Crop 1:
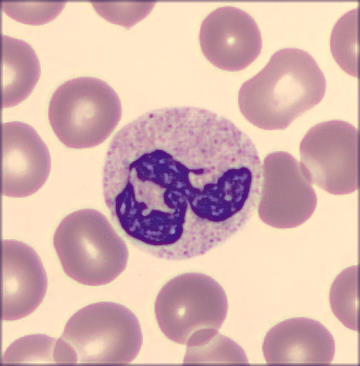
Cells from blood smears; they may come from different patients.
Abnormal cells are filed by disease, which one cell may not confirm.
Neutrophil.
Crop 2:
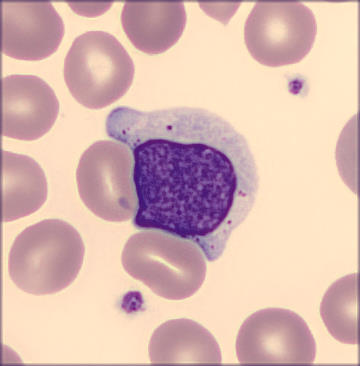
Large granular lymphocyte.
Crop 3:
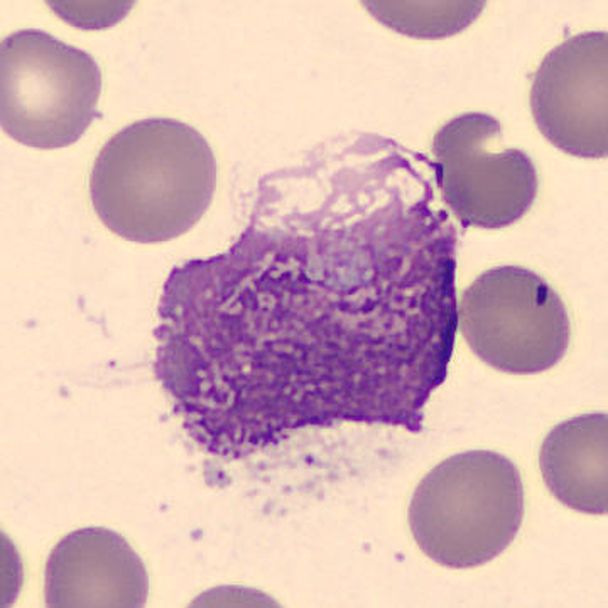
Lysed cell.
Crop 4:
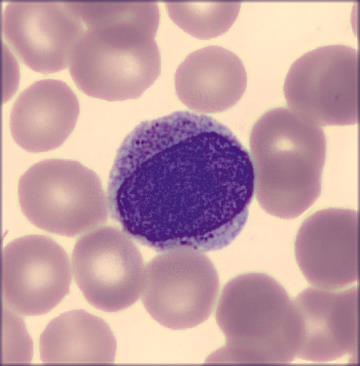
Acute promyelocytic leukemia (AML-M3) cell.
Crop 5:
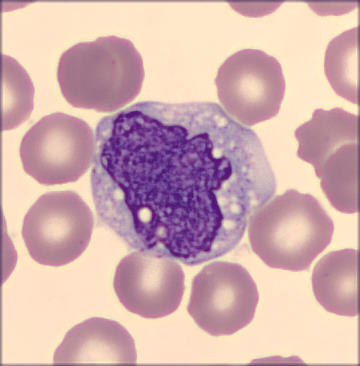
Monocyte.
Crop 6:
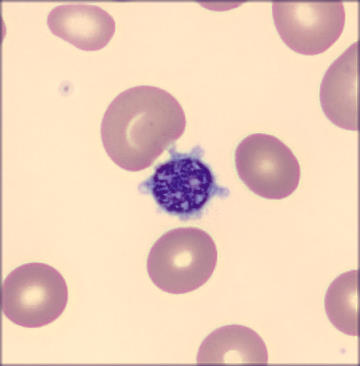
Giant platelet.